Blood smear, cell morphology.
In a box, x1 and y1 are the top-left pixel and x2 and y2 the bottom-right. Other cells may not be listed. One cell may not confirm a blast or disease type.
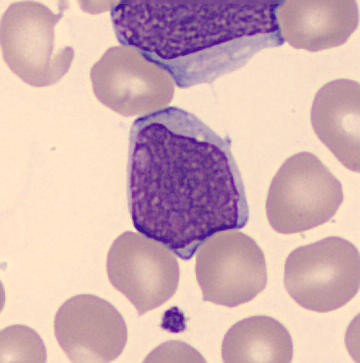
x1=118 y1=98 x2=242 y2=252: mantle cell lymphoma cell